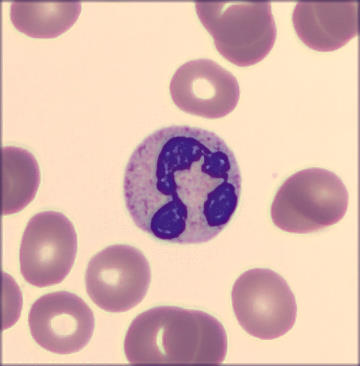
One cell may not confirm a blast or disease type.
Stained blood film.
Cell type: neutrophil.